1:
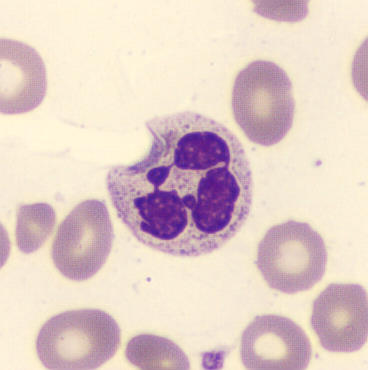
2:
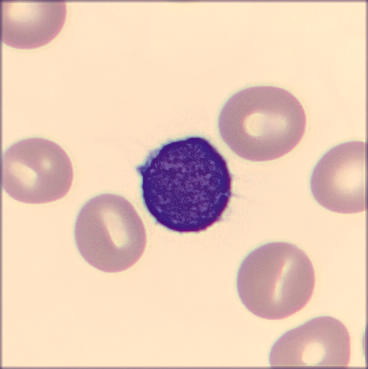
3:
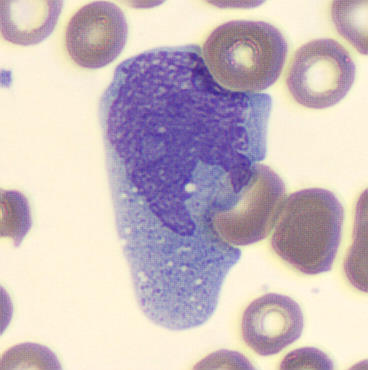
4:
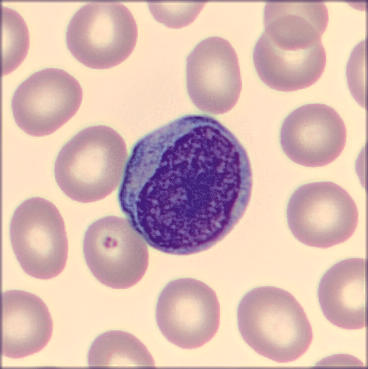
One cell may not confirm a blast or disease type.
Separate pictures from peripheral blood smears.
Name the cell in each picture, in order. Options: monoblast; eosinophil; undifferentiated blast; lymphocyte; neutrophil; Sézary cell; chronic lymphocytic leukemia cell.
1: neutrophil
2: lymphocyte
3: monoblast
4: chronic lymphocytic leukemia cell